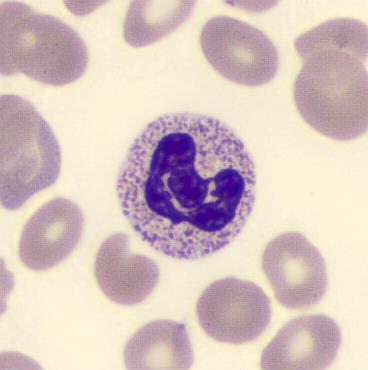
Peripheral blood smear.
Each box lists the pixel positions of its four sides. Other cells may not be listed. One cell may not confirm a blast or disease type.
Neutrophil: left=114, top=108, right=259, bottom=262